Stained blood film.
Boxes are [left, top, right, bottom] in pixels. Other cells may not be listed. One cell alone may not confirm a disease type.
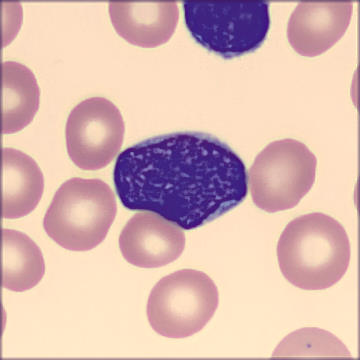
Undifferentiated blast: [113, 127, 247, 231]